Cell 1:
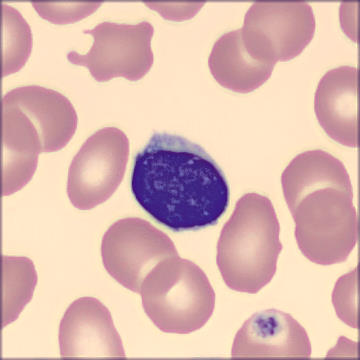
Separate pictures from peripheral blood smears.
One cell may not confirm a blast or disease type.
Chronic lymphocytic leukemia cell.
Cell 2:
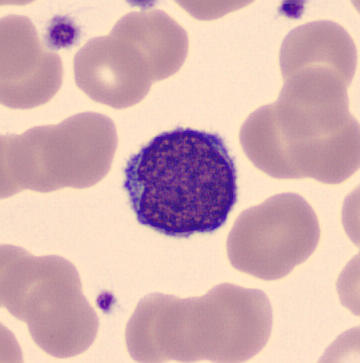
Marginal zone lymphoma cell.
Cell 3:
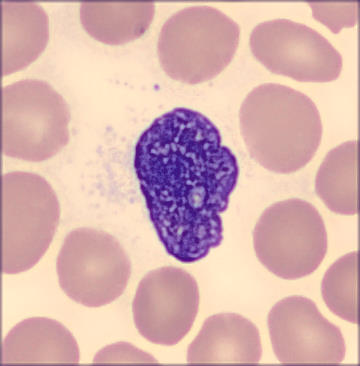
Lysed cell.
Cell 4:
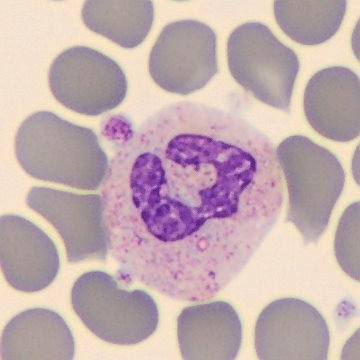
Neutrophil.